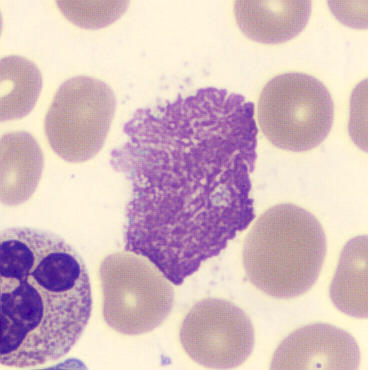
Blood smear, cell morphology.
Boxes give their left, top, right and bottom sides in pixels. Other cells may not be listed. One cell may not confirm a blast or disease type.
left=107, top=80, right=260, bottom=287: lysed cell